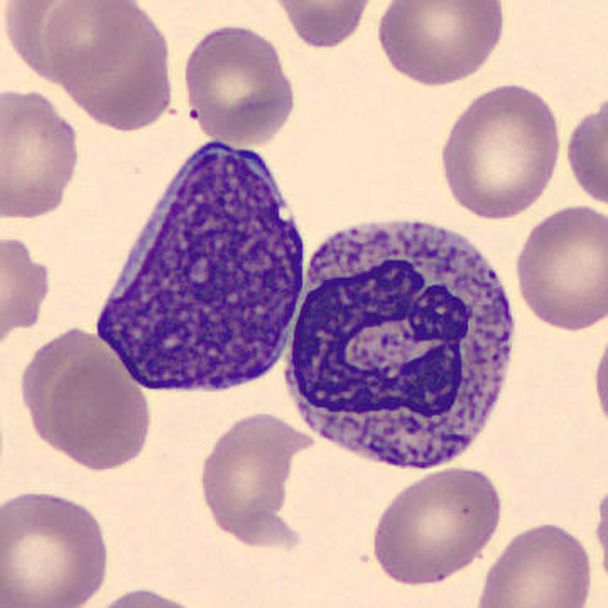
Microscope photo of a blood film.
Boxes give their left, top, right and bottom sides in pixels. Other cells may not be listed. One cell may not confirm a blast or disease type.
left=284, top=218, right=519, bottom=473: neutrophil